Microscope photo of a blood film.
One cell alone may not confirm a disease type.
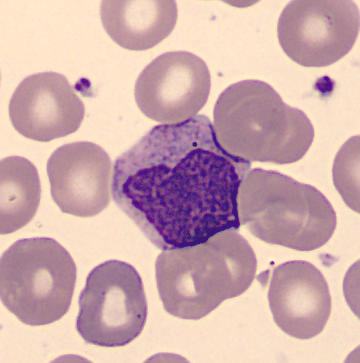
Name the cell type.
This is a metamyelocyte.